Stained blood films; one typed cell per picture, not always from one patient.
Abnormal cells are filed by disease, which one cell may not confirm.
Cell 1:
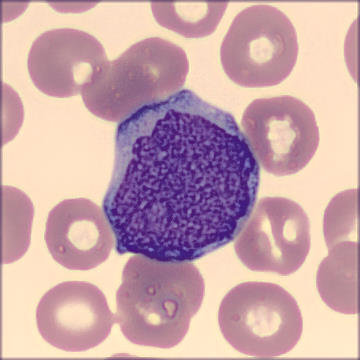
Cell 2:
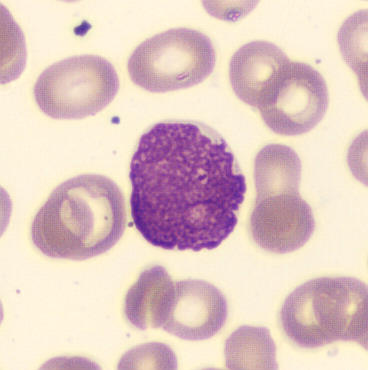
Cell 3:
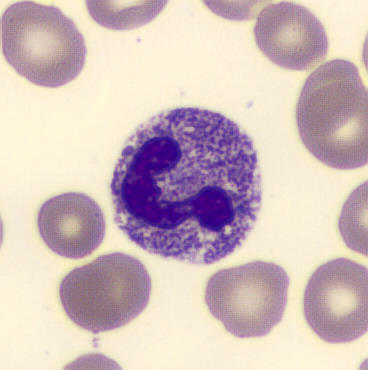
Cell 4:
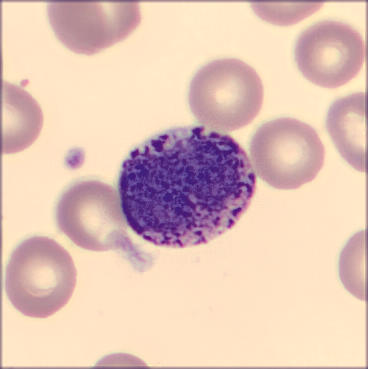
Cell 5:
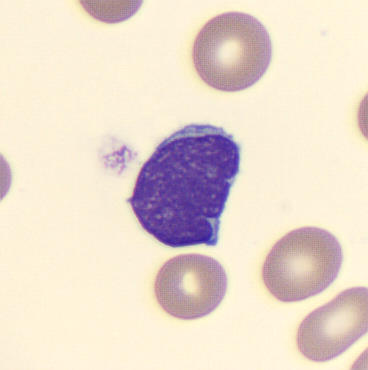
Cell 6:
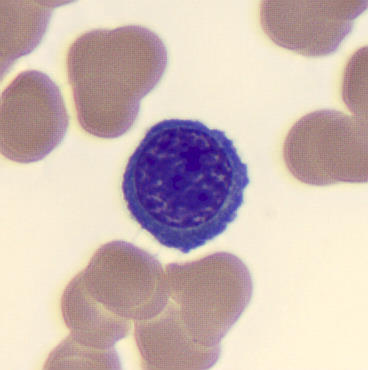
Cell 1: undifferentiated blast
Cell 2: lymphoblast
Cell 3: neutrophil
Cell 4: basophil
Cell 5: mantle cell lymphoma cell
Cell 6: erythroblast